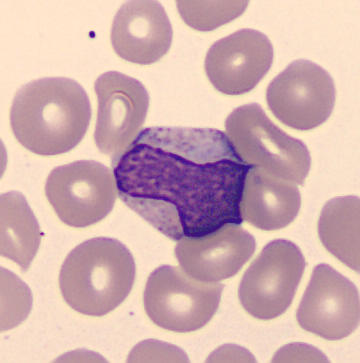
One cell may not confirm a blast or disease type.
Microscope photo of a blood film.
Cell type: metamyelocyte.